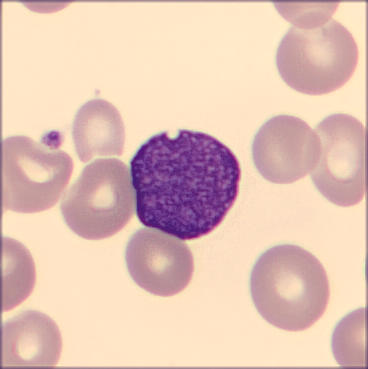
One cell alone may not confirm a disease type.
Blood smear, cell morphology.
Lymphoblast.